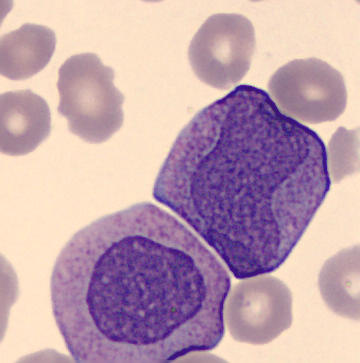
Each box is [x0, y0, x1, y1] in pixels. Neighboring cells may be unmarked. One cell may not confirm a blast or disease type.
Peripheral blood smear.
Acute promyelocytic leukemia (AML-M3) cell: [49, 201, 231, 363]
Acute promyelocytic leukemia (AML-M3) cell: [151, 83, 328, 280]